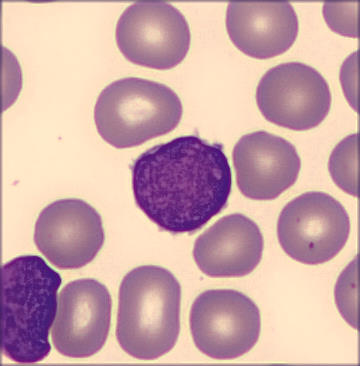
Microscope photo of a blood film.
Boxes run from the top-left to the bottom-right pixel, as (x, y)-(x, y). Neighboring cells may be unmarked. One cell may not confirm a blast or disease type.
Follicular lymphoma cell: (130, 133)-(232, 235)